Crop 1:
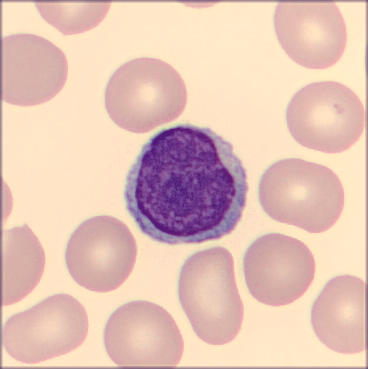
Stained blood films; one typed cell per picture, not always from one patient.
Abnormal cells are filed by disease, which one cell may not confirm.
Lymphocyte.
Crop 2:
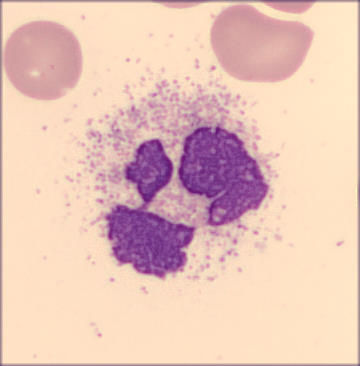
Lysed cell.